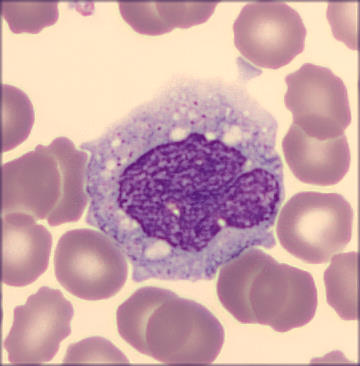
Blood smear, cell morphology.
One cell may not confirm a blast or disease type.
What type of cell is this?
Monocyte.